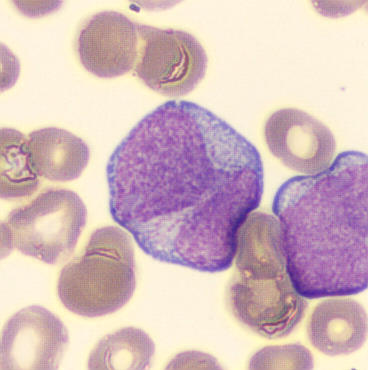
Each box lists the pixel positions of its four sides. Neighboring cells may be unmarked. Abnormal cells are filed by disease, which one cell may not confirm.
Stained blood film.
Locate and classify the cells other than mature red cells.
Acute promyelocytic leukemia (AML-M3) cell: left=101, top=98, right=267, bottom=276
Lysed cell: left=282, top=133, right=368, bottom=316